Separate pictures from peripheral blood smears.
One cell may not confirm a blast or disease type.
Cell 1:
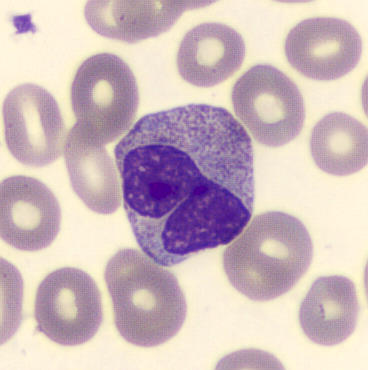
Metamyelocyte.
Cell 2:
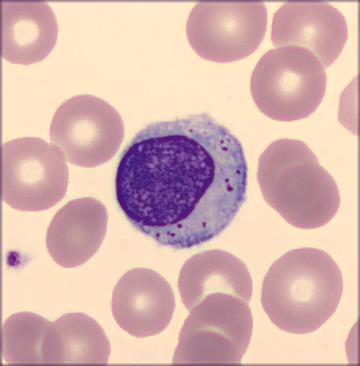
Large granular lymphocyte.